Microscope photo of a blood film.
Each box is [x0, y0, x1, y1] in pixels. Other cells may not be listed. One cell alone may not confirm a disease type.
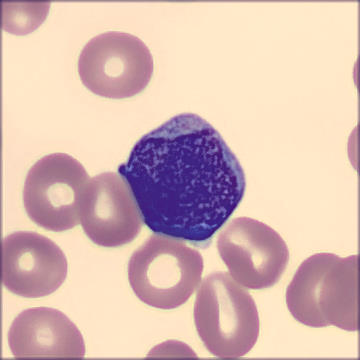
Acute promyelocytic leukemia (AML-M3) cell: [120, 112, 247, 244]